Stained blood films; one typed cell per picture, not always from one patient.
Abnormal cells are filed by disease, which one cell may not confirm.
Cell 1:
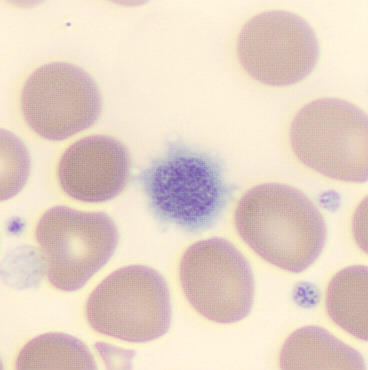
Giant platelet.
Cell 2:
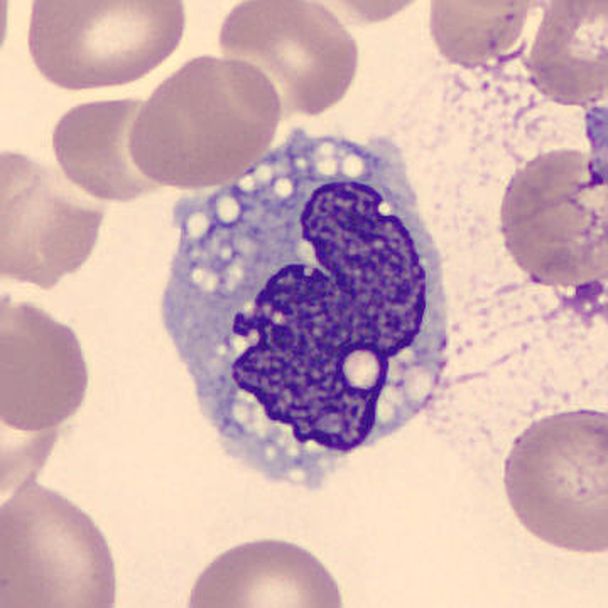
Monocyte.